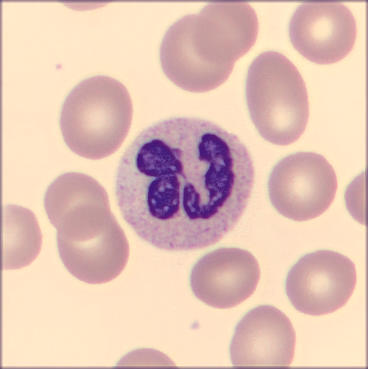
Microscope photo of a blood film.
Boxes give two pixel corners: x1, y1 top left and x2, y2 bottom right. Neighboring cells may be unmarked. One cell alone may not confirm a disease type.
Neutrophil: x1=114 y1=113 x2=254 y2=254